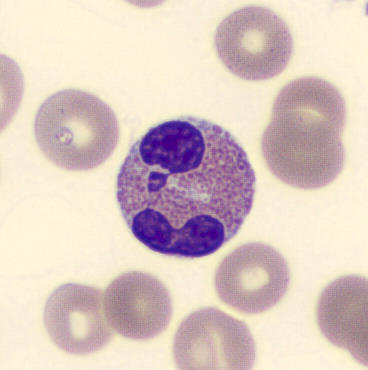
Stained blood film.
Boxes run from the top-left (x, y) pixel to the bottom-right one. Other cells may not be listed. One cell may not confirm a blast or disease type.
(114, 112) to (259, 262): eosinophil